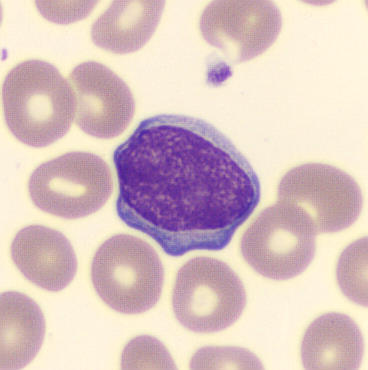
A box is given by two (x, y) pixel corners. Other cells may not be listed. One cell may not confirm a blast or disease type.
Blood smear, cell morphology.
(111, 110)-(263, 258): hyperbasophilic/activated lymphocyte